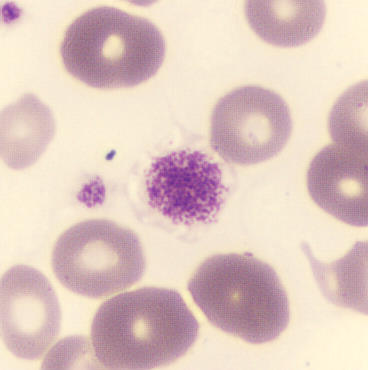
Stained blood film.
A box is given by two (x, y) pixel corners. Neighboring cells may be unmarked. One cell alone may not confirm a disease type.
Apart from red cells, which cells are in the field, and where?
Giant platelet: (141, 147)-(230, 229)